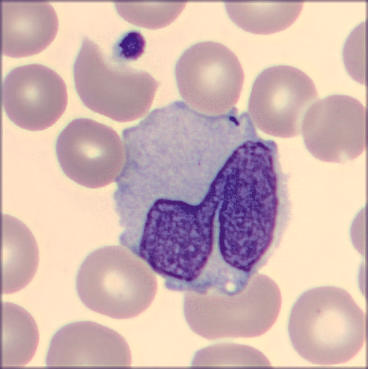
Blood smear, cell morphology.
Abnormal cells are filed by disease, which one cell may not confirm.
The cell is a monocyte.